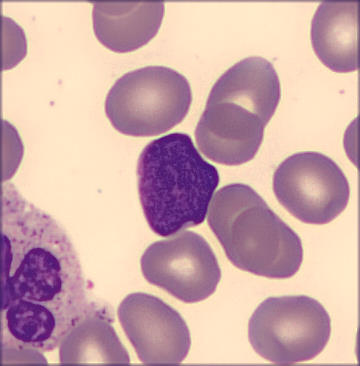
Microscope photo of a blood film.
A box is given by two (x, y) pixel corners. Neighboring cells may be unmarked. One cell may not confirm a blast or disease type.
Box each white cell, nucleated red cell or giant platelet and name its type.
Neutrophil: (0, 187)-(110, 317)
Follicular lymphoma cell: (133, 132)-(218, 236)